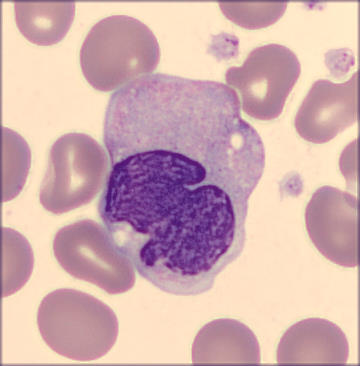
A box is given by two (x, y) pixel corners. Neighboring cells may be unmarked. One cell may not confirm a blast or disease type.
Microscope photo of a blood film.
(97, 66)-(265, 299): monocyte